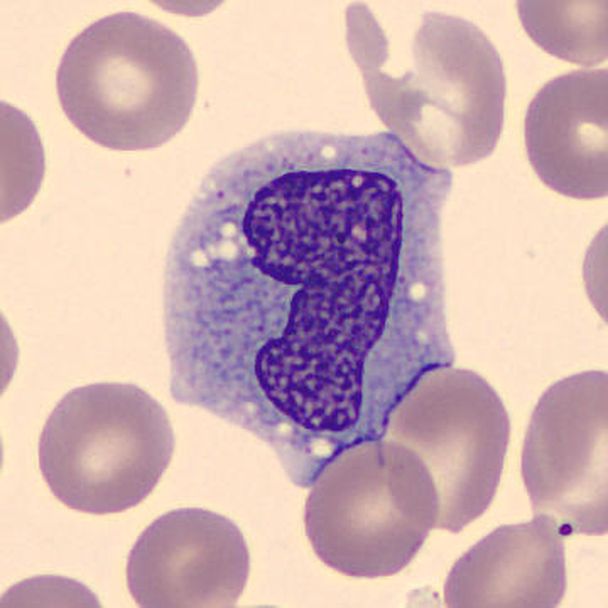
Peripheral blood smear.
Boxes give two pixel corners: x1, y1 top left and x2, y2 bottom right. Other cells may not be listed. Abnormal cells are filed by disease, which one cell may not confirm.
Monocyte: x1=162 y1=129 x2=453 y2=485